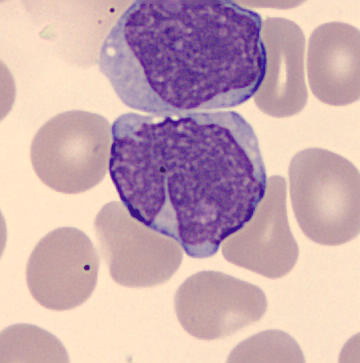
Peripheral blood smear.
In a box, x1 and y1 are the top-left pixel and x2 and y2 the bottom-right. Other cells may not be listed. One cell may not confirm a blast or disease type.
Mantle cell lymphoma cell: x1=100 y1=0 x2=264 y2=120
Mantle cell lymphoma cell: x1=113 y1=107 x2=267 y2=258